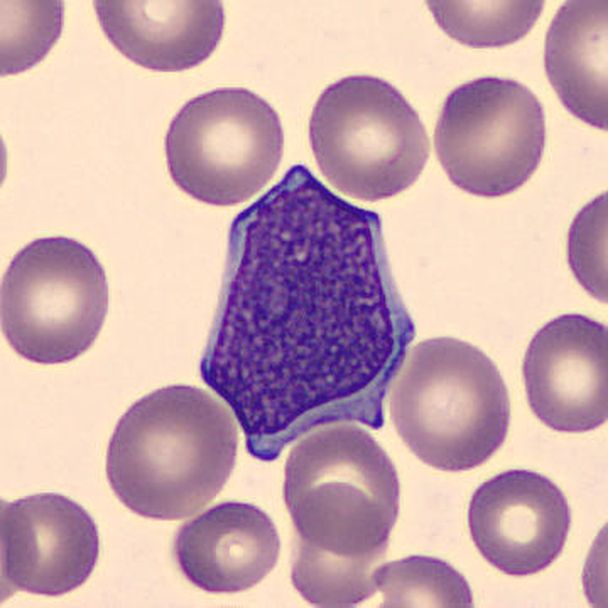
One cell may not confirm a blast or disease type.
Stained blood film.
Classified as a myeloblast.